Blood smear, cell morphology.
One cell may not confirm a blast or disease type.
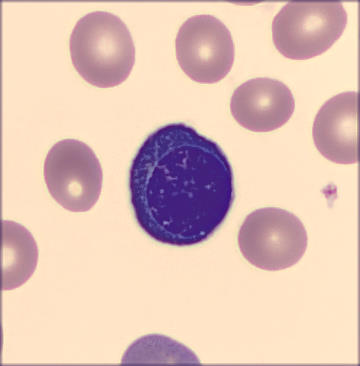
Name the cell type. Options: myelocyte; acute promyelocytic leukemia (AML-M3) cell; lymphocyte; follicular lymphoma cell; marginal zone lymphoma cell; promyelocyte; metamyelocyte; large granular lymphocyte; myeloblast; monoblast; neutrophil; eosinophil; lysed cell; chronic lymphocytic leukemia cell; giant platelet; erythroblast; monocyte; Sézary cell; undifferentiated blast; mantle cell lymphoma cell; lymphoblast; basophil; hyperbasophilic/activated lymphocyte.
This is an erythroblast.